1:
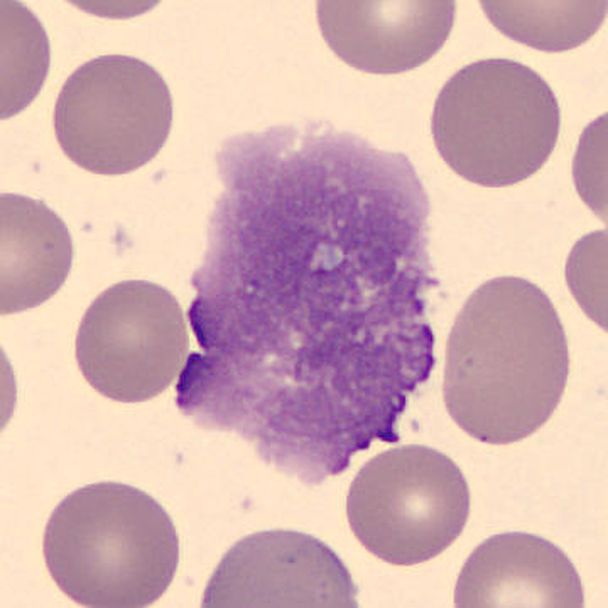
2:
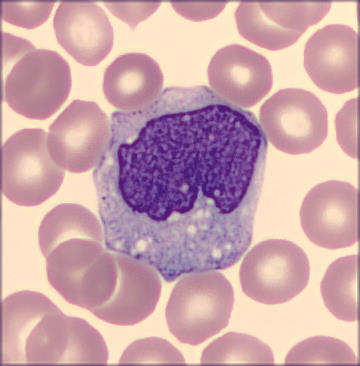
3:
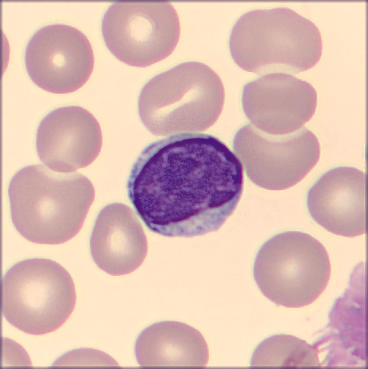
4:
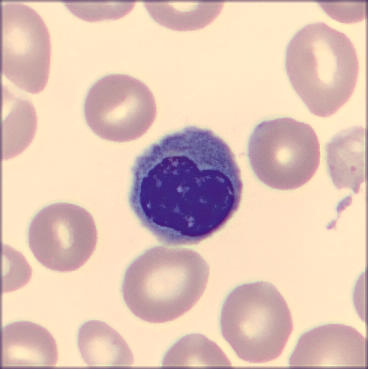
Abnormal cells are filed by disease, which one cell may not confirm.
Separate pictures from peripheral blood smears.
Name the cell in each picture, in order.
1: lysed cell
2: monocyte
3: chronic lymphocytic leukemia cell
4: erythroblast